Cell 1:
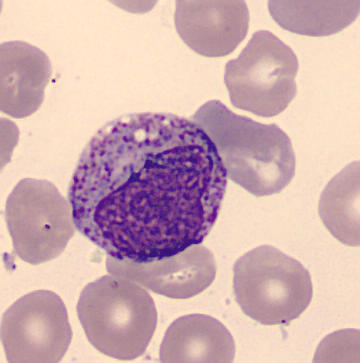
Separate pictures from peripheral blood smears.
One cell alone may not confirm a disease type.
Myelocyte.
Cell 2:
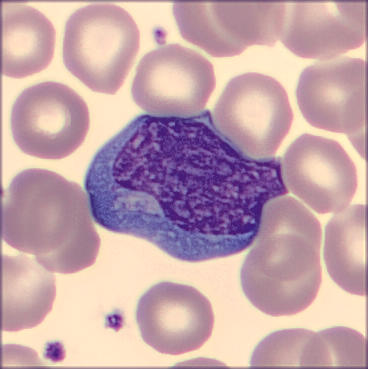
Hyperbasophilic/activated lymphocyte.